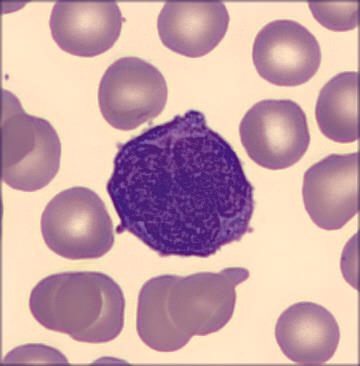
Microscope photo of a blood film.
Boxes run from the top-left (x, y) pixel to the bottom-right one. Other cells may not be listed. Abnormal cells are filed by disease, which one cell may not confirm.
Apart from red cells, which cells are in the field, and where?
Acute promyelocytic leukemia (AML-M3) cell: (105, 109) to (256, 259)